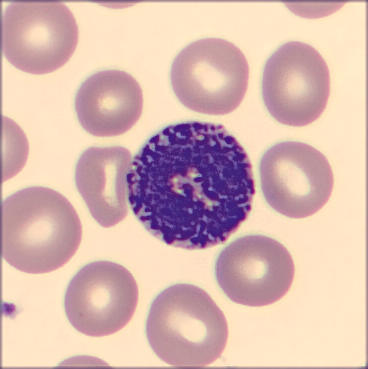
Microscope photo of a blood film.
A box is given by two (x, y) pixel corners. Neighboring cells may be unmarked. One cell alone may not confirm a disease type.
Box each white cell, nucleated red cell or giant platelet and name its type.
Basophil: (123, 117)-(257, 252)